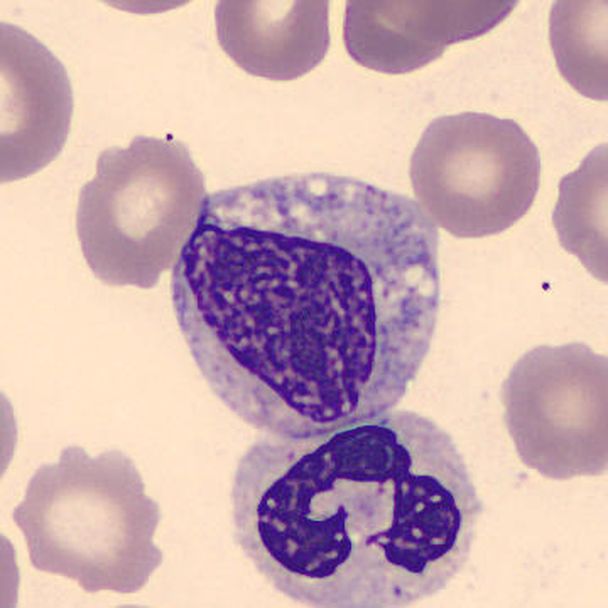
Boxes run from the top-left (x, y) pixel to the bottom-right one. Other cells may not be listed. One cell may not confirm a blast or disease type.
Blood smear, cell morphology.
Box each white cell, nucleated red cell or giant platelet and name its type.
Myelocyte: (182, 160) to (442, 392)
Neutrophil: (227, 406) to (483, 608)